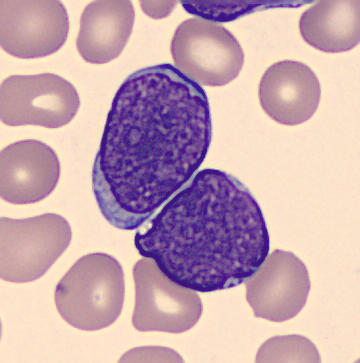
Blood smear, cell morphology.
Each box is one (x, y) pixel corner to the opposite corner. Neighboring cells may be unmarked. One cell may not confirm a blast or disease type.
(90, 61) to (215, 231): lymphoblast
(135, 167) to (270, 291): lymphoblast